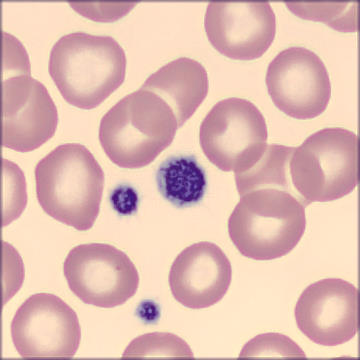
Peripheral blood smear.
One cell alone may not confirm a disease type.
Classified as a giant platelet.